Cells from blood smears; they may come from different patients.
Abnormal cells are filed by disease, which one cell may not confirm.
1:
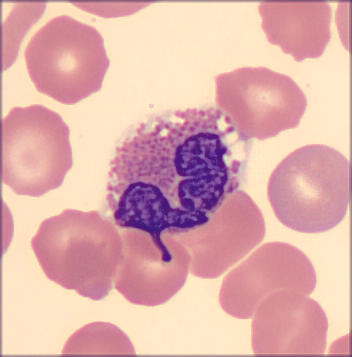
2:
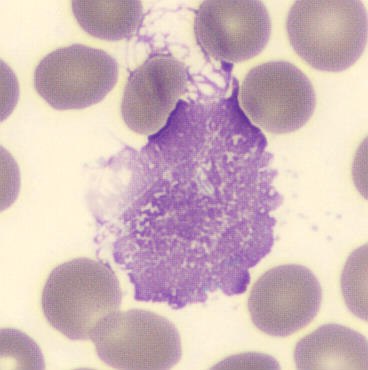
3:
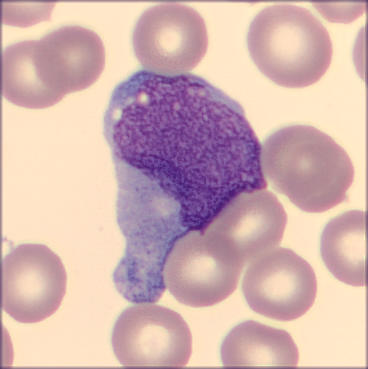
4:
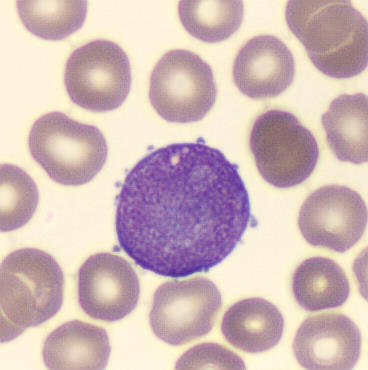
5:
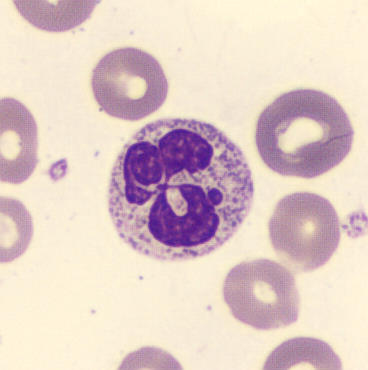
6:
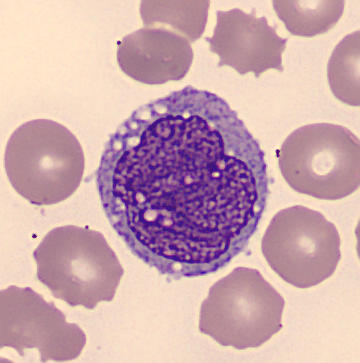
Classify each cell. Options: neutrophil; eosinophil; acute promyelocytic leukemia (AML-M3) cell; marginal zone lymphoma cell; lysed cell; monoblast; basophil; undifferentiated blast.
1: eosinophil
2: lysed cell
3: monoblast
4: undifferentiated blast
5: neutrophil
6: monoblast